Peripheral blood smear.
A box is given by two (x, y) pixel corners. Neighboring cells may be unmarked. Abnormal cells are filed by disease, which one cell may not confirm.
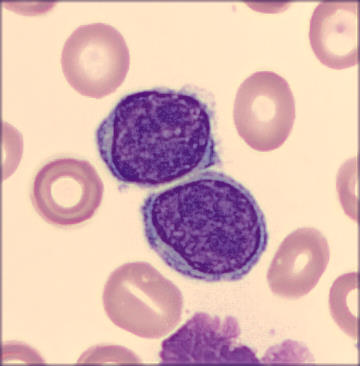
Chronic lymphocytic leukemia cell: (95, 83)-(220, 190)
Chronic lymphocytic leukemia cell: (140, 169)-(268, 284)